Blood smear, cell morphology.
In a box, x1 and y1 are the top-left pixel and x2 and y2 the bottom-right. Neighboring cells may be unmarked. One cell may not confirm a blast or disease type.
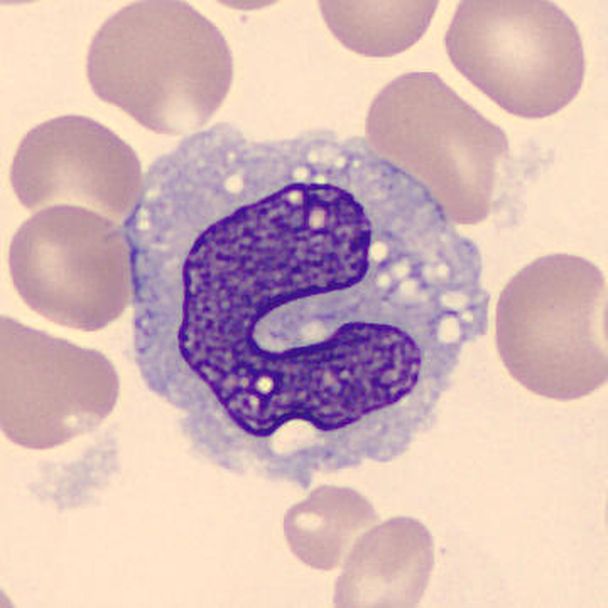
x1=131 y1=116 x2=480 y2=487: monocyte